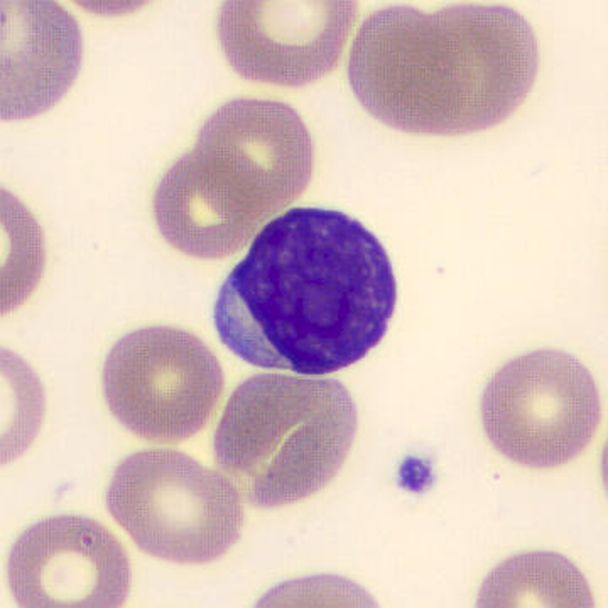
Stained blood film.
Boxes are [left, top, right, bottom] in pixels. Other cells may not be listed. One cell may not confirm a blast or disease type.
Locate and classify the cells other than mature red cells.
Undifferentiated blast: [212, 202, 400, 376]